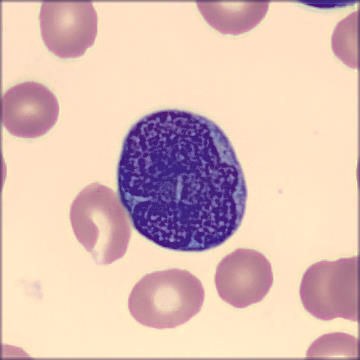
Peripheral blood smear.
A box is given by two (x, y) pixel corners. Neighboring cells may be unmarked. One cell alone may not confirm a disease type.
Acute promyelocytic leukemia (AML-M3) cell: (114, 105)-(250, 253)